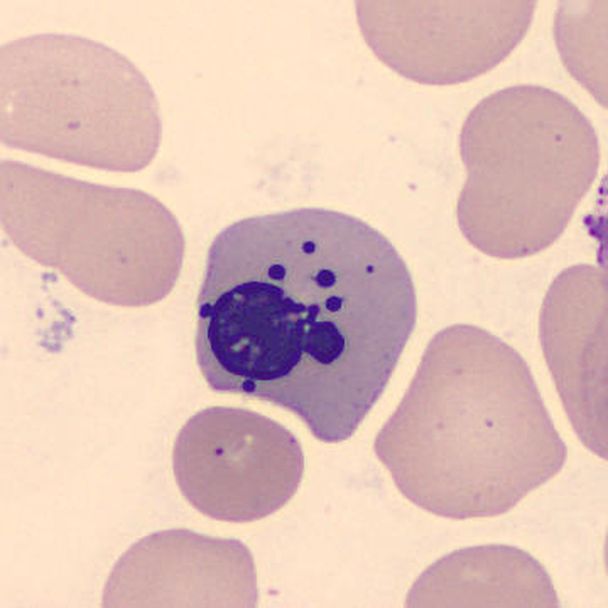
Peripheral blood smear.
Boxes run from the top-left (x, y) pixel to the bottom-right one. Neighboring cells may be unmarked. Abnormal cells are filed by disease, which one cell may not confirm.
Erythroblast: (193, 204) to (420, 443)